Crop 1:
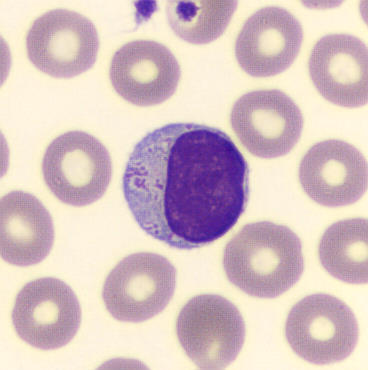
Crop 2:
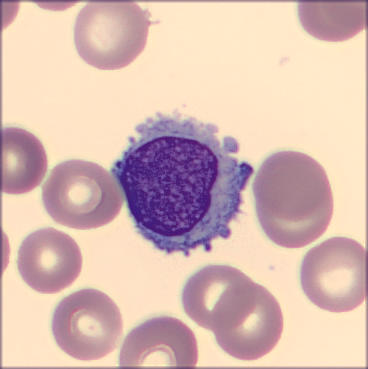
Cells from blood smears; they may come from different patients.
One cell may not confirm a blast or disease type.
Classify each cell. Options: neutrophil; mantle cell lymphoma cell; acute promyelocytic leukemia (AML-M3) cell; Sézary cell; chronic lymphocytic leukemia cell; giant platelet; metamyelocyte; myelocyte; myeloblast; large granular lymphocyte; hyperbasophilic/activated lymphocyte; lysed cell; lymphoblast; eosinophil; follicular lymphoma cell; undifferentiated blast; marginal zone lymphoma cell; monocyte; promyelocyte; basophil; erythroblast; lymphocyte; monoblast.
Crop 1: large granular lymphocyte
Crop 2: marginal zone lymphoma cell